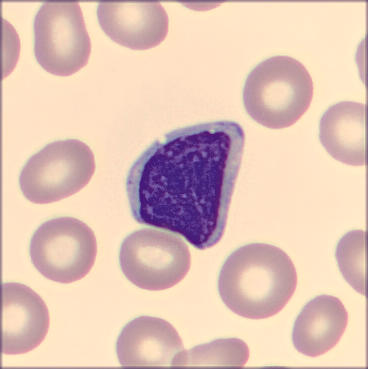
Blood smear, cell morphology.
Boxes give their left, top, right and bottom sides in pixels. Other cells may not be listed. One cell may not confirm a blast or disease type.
left=124, top=118, right=246, bottom=249: chronic lymphocytic leukemia cell